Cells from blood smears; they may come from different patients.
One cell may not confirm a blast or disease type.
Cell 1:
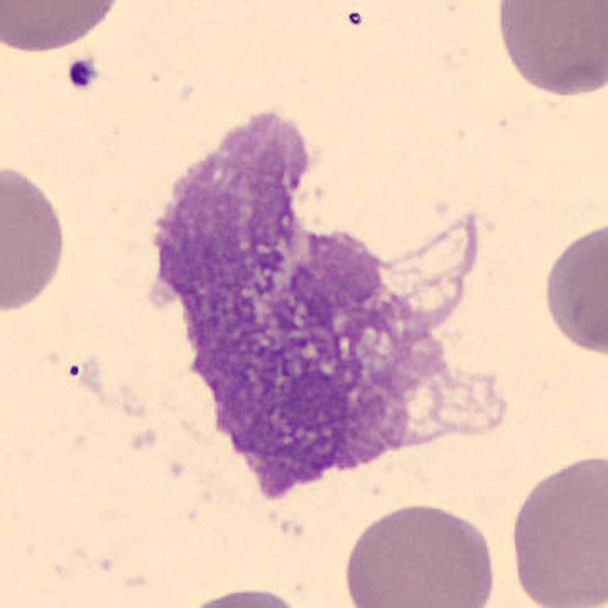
Lysed cell.
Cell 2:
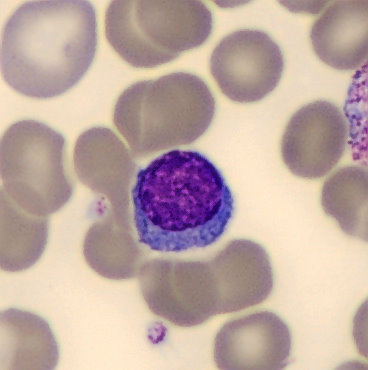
Lymphocyte.
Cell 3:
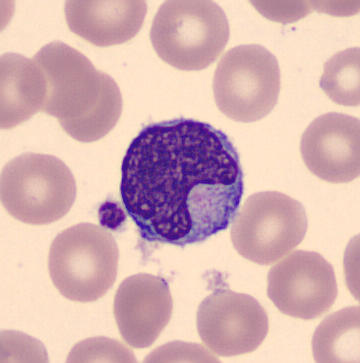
Hyperbasophilic/activated lymphocyte.